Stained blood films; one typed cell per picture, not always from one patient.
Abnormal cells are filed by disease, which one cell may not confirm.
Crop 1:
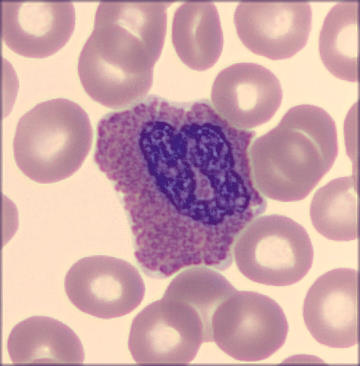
Eosinophil.
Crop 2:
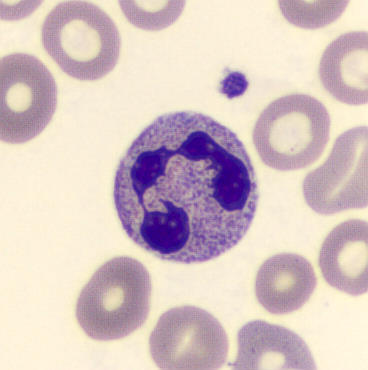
Neutrophil.
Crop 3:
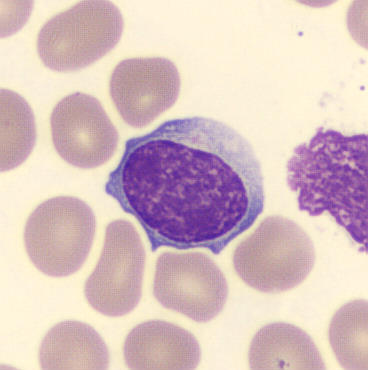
Hyperbasophilic/activated lymphocyte.